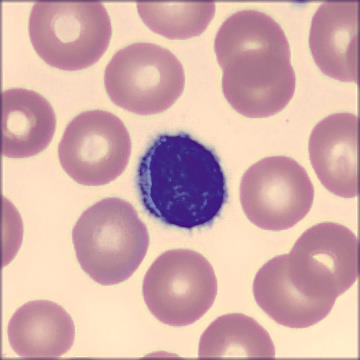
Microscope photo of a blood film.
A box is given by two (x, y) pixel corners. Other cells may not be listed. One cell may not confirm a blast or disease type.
(135, 129)-(229, 231): chronic lymphocytic leukemia cell